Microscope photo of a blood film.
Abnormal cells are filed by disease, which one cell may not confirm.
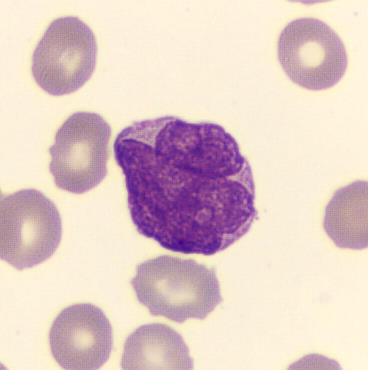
Classified as an acute promyelocytic leukemia (AML-M3) cell.